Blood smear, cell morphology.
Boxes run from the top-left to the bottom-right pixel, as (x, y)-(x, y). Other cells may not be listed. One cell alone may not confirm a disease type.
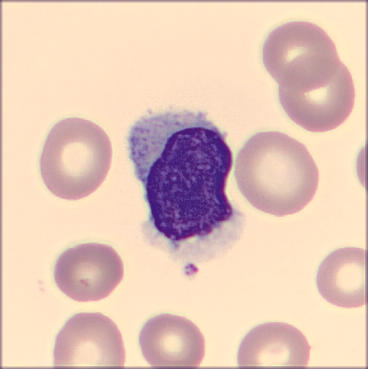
Large granular lymphocyte: (126, 107)-(243, 263)